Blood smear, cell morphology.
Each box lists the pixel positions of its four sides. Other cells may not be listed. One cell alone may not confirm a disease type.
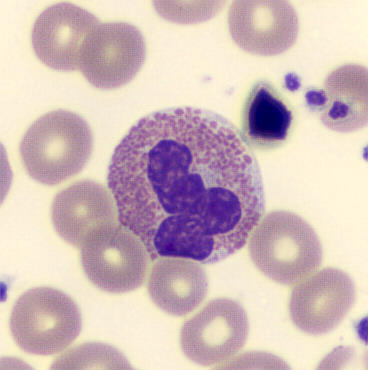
Eosinophil: left=104, top=105, right=267, bottom=266